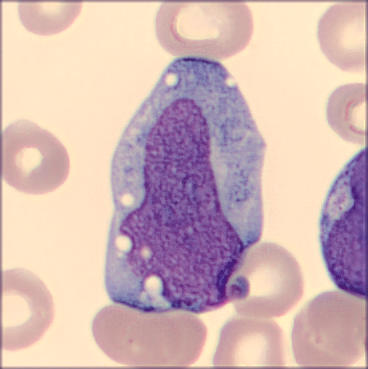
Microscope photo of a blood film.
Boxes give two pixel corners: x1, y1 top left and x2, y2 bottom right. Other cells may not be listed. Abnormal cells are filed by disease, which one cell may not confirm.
Monoblast: x1=104 y1=52 x2=266 y2=316